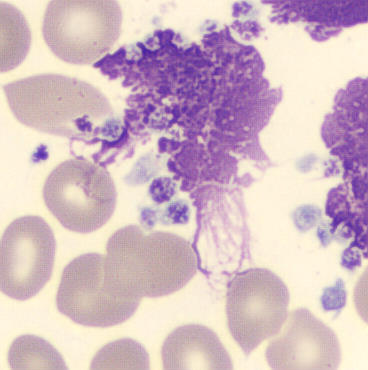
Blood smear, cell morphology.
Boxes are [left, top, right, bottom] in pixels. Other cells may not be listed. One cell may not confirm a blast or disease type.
Lysed cell: [93, 2, 284, 184]